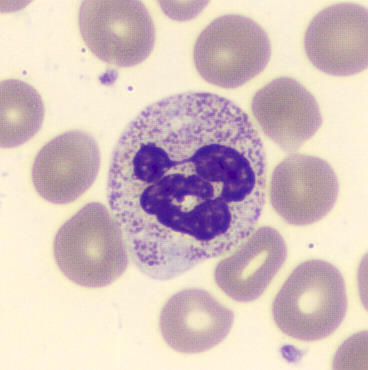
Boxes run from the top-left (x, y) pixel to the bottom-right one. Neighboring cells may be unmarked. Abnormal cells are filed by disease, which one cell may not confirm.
Blood smear, cell morphology.
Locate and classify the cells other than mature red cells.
Neutrophil: (107, 88) to (267, 283)